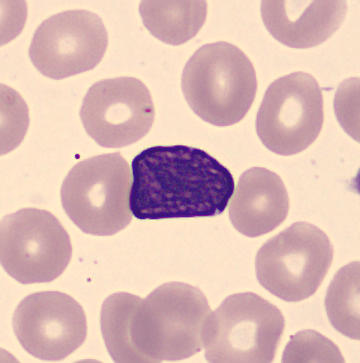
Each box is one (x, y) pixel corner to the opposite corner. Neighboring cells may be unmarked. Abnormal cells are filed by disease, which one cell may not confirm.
Peripheral blood smear.
Follicular lymphoma cell: (126, 141) to (235, 220)